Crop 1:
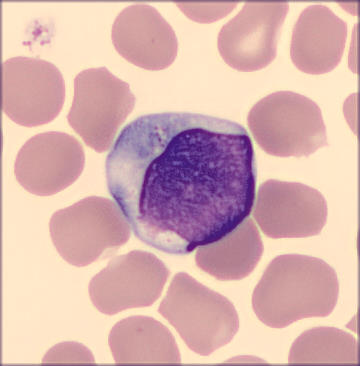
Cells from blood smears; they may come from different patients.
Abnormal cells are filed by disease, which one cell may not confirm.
Hyperbasophilic/activated lymphocyte.
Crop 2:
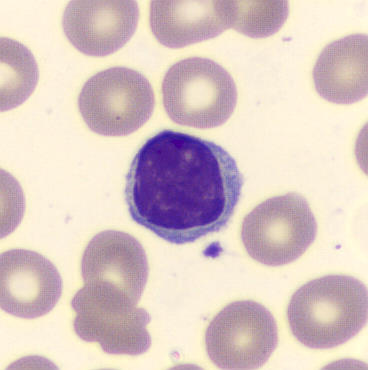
Chronic lymphocytic leukemia cell.